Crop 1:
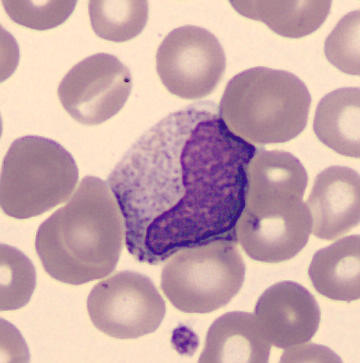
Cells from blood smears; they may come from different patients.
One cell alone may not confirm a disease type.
Metamyelocyte.
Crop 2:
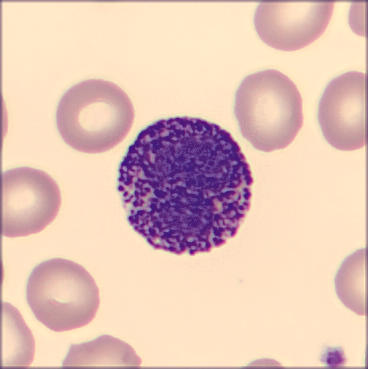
Basophil.